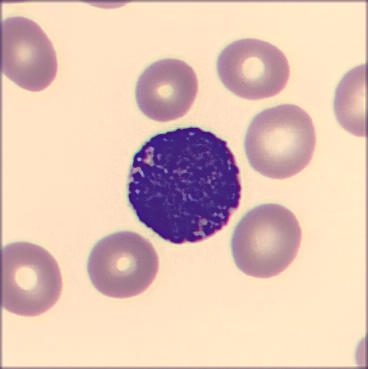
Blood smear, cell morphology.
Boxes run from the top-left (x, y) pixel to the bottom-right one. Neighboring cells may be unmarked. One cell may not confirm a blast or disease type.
(126, 125) to (242, 245): basophil